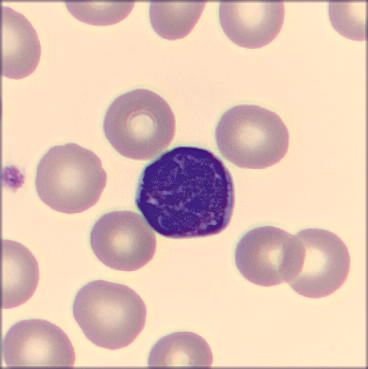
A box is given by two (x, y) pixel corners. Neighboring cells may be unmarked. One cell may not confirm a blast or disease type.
Peripheral blood smear.
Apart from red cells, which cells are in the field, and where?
Chronic lymphocytic leukemia cell: (133, 142)-(235, 240)